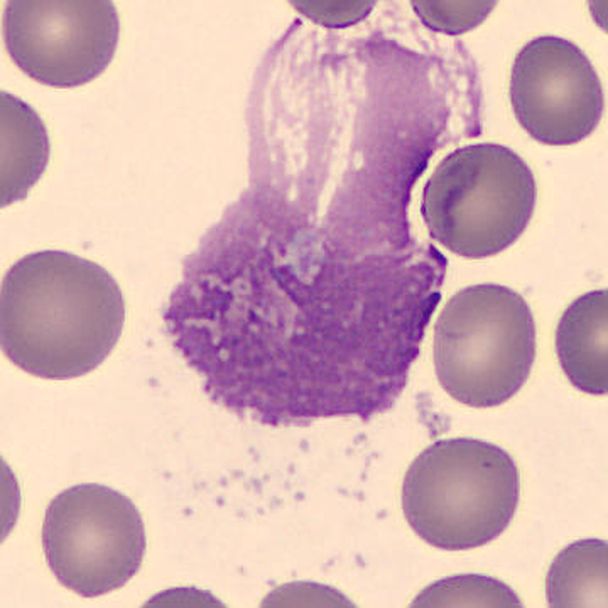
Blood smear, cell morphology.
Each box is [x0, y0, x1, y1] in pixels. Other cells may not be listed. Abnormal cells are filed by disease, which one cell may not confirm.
Lysed cell: [157, 190, 437, 430]